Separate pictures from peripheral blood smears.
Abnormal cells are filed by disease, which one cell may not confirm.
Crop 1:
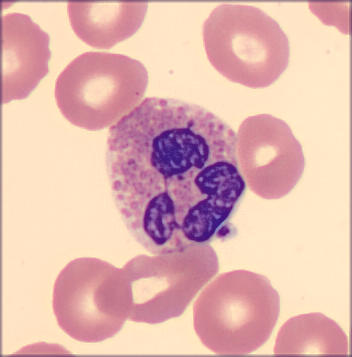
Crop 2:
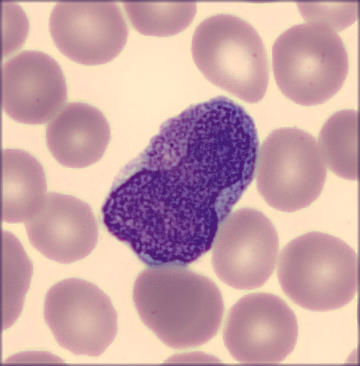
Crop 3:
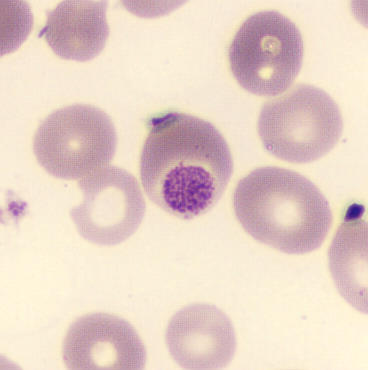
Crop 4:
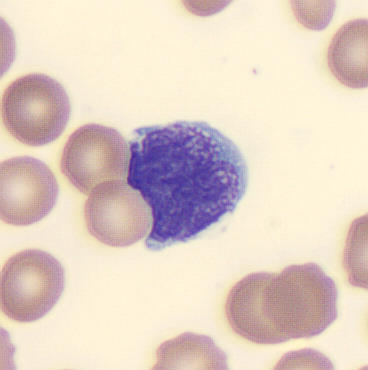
Crop 1: eosinophil
Crop 2: acute promyelocytic leukemia (AML-M3) cell
Crop 3: giant platelet
Crop 4: lymphoblast